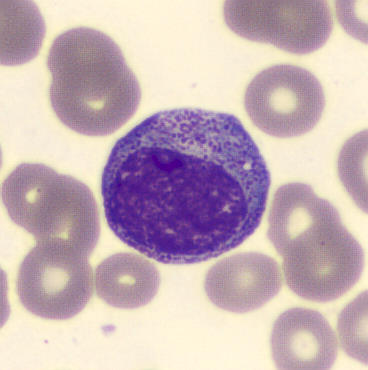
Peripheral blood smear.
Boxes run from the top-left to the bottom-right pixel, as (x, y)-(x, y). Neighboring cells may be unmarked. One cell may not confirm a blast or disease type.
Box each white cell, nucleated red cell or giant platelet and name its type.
Promyelocyte: (97, 104)-(273, 267)